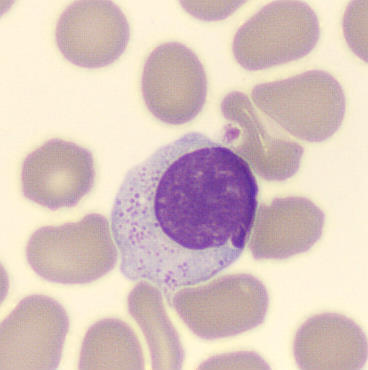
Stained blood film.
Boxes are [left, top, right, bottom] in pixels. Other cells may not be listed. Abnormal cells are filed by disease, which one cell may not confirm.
[109, 130, 259, 291]: large granular lymphocyte